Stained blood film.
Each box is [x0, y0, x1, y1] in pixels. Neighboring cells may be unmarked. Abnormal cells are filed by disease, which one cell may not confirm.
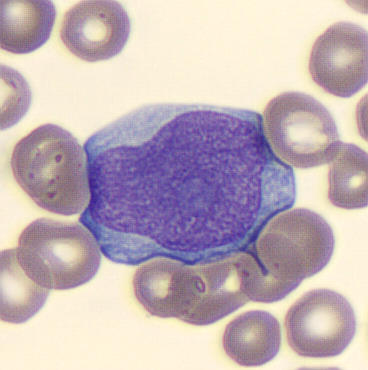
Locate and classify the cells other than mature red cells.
Monoblast: [77, 92, 301, 269]